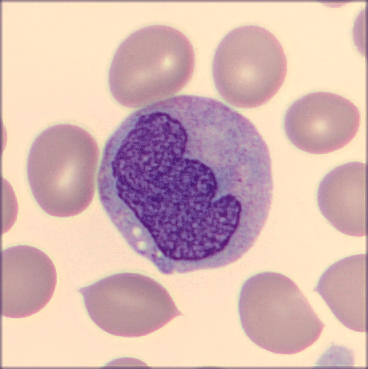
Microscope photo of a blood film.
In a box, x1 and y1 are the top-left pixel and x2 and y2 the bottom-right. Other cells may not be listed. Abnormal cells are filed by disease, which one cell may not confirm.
Monocyte: x1=94 y1=93 x2=275 y2=277